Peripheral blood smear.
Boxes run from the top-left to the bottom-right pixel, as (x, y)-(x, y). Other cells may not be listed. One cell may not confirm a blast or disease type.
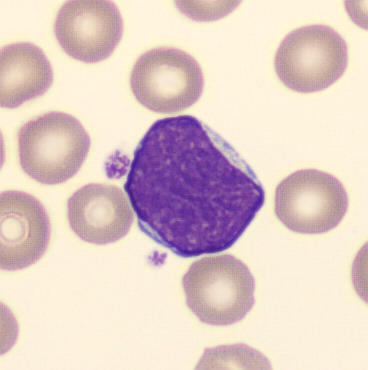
Mantle cell lymphoma cell: (122, 112)-(266, 261)